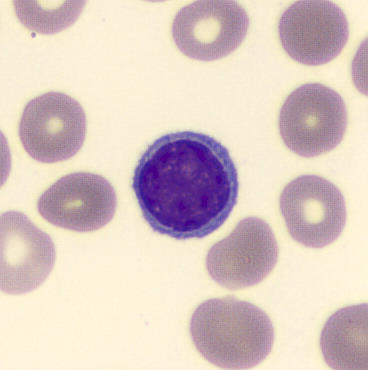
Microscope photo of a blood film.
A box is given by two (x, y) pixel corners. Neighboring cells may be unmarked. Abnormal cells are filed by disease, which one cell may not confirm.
Lymphocyte: (131, 125)-(242, 241)